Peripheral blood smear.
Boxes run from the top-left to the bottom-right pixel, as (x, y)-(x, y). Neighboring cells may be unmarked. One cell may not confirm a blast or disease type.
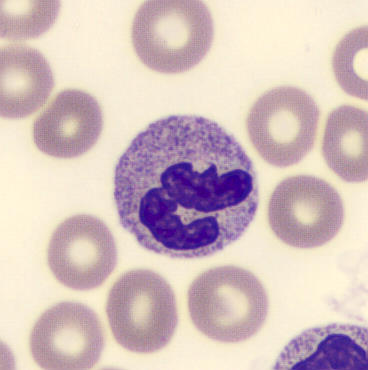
(110, 112)-(262, 263): neutrophil